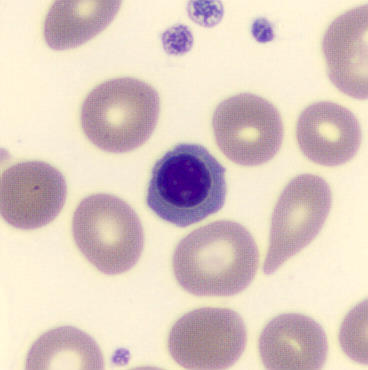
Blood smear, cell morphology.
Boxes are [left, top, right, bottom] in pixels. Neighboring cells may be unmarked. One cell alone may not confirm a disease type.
Erythroblast: [144, 141, 229, 226]